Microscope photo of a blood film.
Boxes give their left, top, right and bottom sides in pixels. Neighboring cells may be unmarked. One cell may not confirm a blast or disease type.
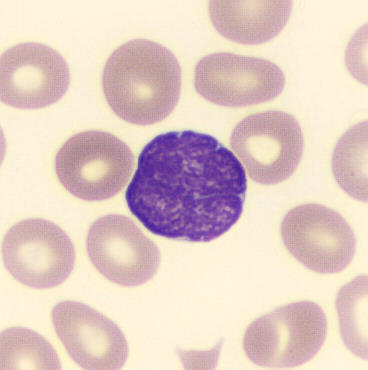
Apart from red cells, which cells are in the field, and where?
Mantle cell lymphoma cell: left=125, top=126, right=249, bottom=245